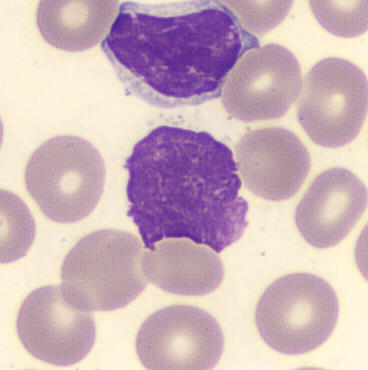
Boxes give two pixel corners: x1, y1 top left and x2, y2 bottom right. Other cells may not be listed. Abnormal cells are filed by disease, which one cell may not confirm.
Microscope photo of a blood film.
x1=86 y1=5 x2=236 y2=109: hyperbasophilic/activated lymphocyte
x1=123 y1=123 x2=246 y2=255: lysed cell